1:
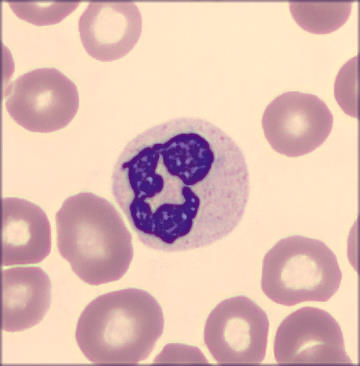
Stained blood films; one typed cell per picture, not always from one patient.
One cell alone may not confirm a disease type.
Neutrophil.
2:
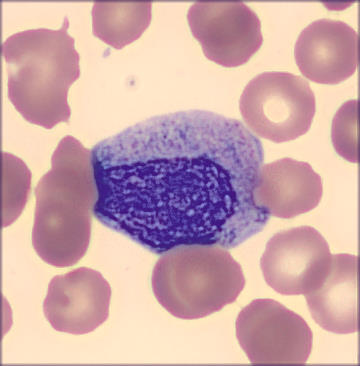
Myelocyte.
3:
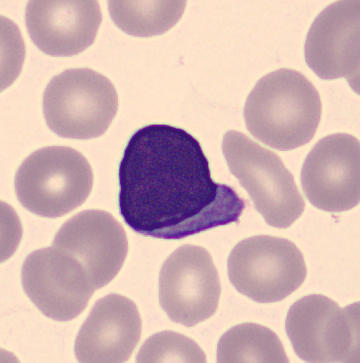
Sézary cell.
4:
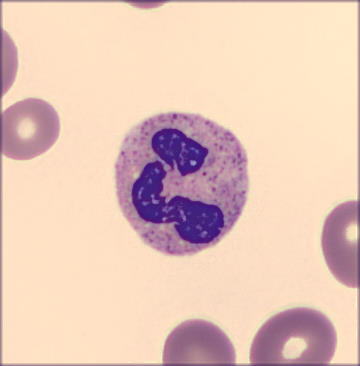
Neutrophil.